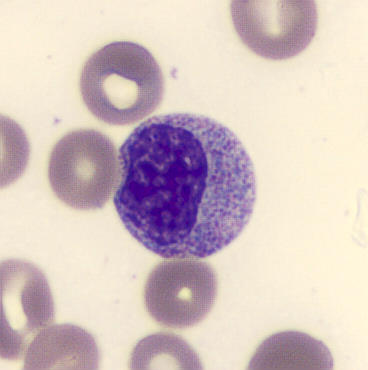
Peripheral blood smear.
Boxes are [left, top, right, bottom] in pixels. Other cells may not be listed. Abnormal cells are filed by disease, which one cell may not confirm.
Myelocyte: [111, 110, 260, 262]